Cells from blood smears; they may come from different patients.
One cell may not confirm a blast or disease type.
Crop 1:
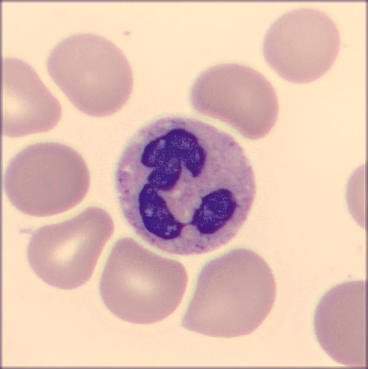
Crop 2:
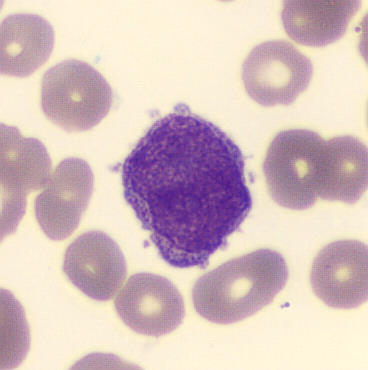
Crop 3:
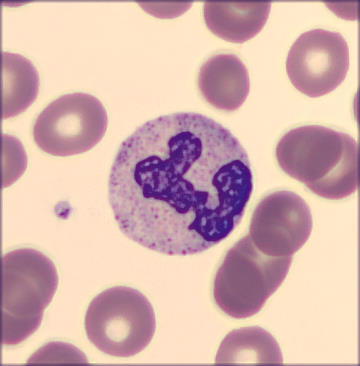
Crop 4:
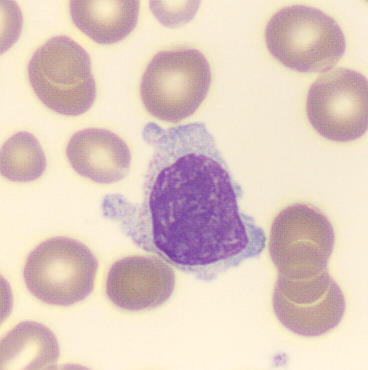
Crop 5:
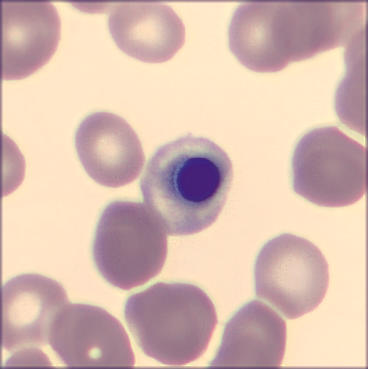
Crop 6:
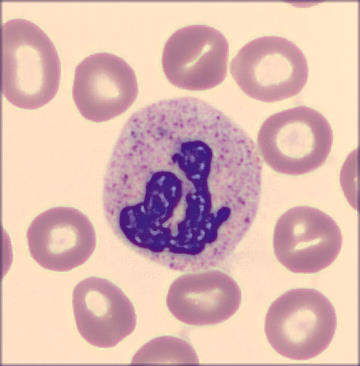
Crop 1: neutrophil
Crop 2: acute promyelocytic leukemia (AML-M3) cell
Crop 3: neutrophil
Crop 4: large granular lymphocyte
Crop 5: erythroblast
Crop 6: neutrophil